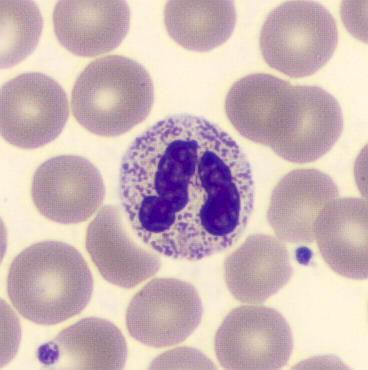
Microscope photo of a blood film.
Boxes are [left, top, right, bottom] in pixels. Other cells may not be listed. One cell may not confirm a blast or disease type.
Neutrophil: [116, 111, 257, 263]